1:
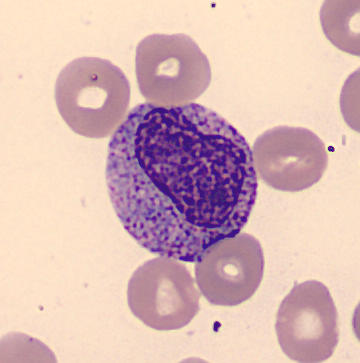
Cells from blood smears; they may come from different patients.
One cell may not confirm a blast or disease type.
Metamyelocyte.
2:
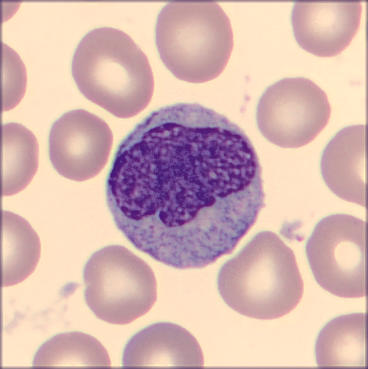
Monocyte.
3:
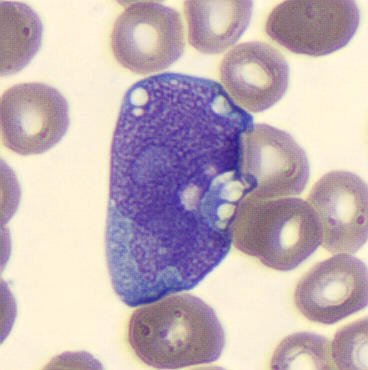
Monoblast.
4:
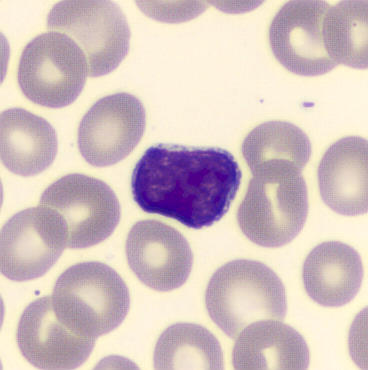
Chronic lymphocytic leukemia cell.